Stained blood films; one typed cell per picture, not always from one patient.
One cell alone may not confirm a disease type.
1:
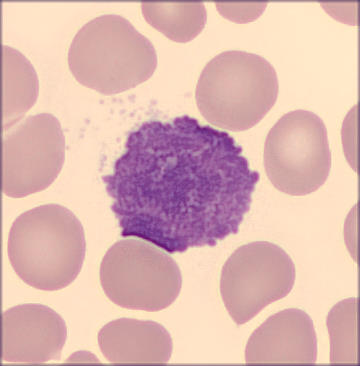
Lysed cell.
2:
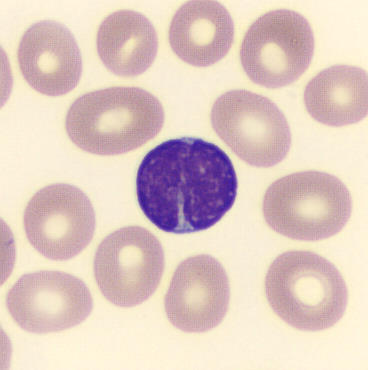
Mantle cell lymphoma cell.